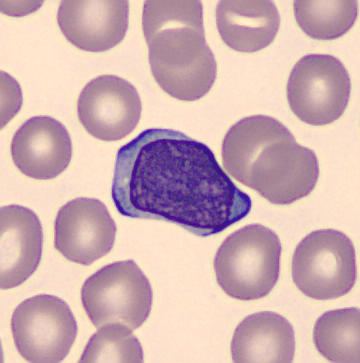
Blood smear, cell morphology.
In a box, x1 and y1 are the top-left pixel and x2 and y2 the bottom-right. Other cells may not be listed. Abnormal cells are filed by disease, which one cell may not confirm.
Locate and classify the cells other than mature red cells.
Lymphocyte: x1=108 y1=124 x2=248 y2=238